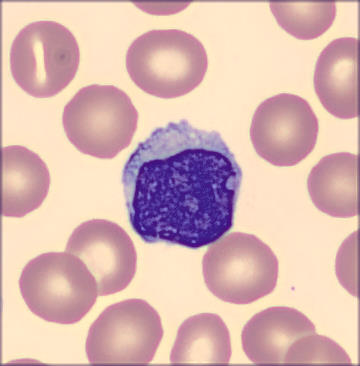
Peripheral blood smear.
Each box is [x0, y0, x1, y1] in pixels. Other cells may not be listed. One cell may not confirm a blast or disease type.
[120, 119, 244, 250]: marginal zone lymphoma cell